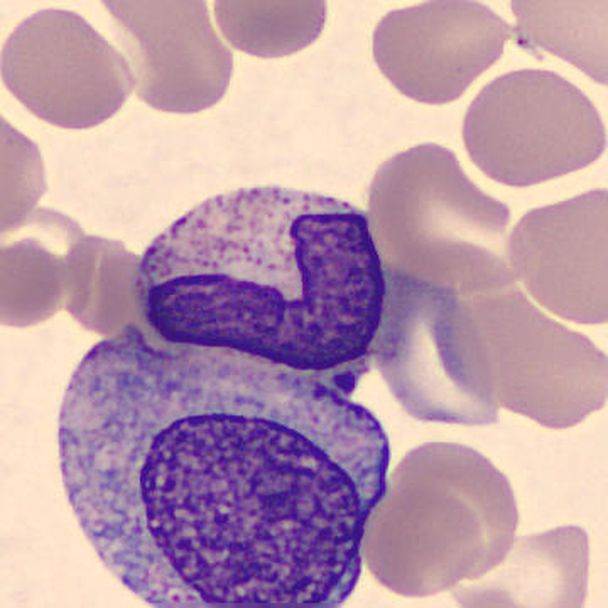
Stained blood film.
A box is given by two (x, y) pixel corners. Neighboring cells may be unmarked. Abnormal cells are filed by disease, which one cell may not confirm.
Metamyelocyte: (133, 176)-(389, 421)